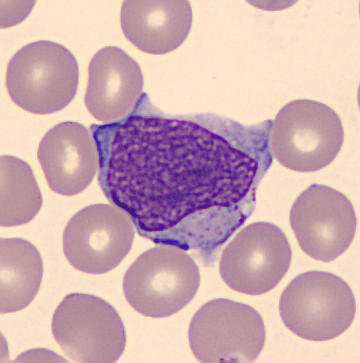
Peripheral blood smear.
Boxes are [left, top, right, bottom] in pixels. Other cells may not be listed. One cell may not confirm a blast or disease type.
[91, 94, 272, 264]: hyperbasophilic/activated lymphocyte